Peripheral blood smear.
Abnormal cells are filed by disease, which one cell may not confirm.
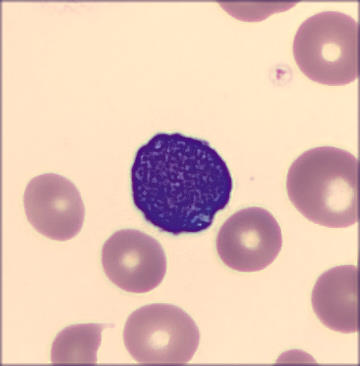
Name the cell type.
Lymphoblast.